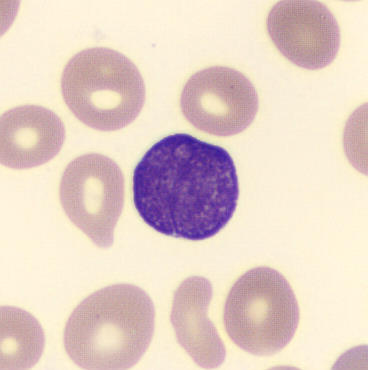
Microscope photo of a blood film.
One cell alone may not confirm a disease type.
The cell is a mantle cell lymphoma cell.